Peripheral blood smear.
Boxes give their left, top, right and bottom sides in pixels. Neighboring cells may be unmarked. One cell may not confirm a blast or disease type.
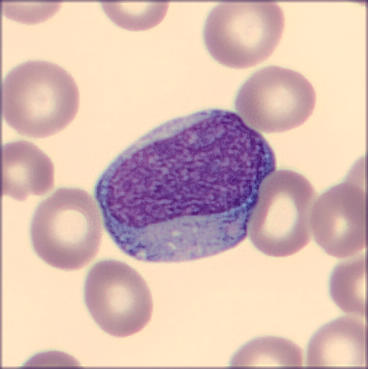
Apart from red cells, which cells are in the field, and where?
Myeloblast: left=92, top=106, right=272, bottom=265